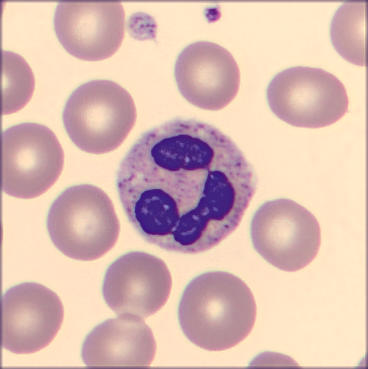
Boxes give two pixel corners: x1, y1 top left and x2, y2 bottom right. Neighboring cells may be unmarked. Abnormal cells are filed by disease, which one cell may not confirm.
Peripheral blood smear.
Neutrophil: x1=114 y1=117 x2=256 y2=257